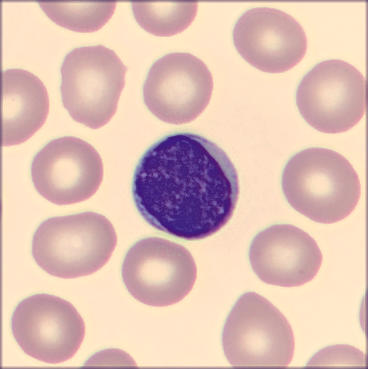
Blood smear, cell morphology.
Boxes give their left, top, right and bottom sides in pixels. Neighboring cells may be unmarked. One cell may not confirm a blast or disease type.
left=129, top=130, right=240, bottom=240: chronic lymphocytic leukemia cell